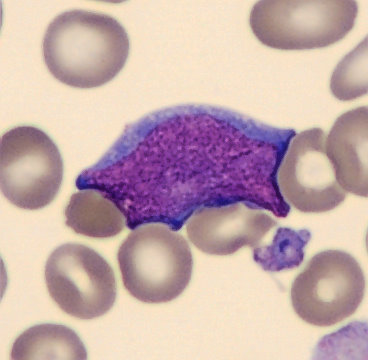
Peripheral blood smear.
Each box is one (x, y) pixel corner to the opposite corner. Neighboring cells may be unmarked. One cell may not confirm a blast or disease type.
Undifferentiated blast: (77, 99) to (292, 241)